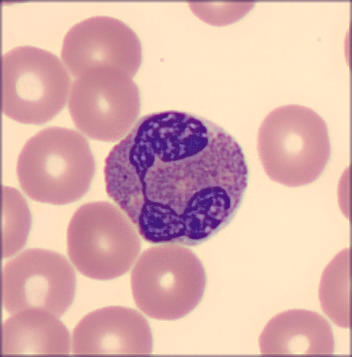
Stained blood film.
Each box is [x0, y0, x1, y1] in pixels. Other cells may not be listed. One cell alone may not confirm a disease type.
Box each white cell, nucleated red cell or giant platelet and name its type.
Eosinophil: [103, 107, 249, 246]